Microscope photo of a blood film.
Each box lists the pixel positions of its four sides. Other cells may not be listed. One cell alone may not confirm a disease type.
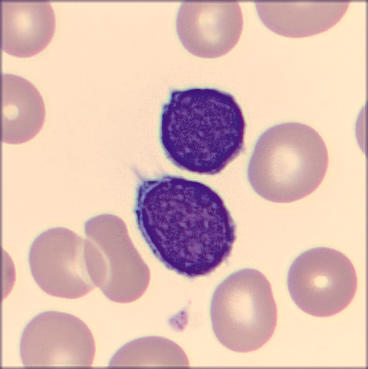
Lymphoblast: left=133, top=174, right=237, bottom=277
Lymphoblast: left=157, top=84, right=245, bottom=175